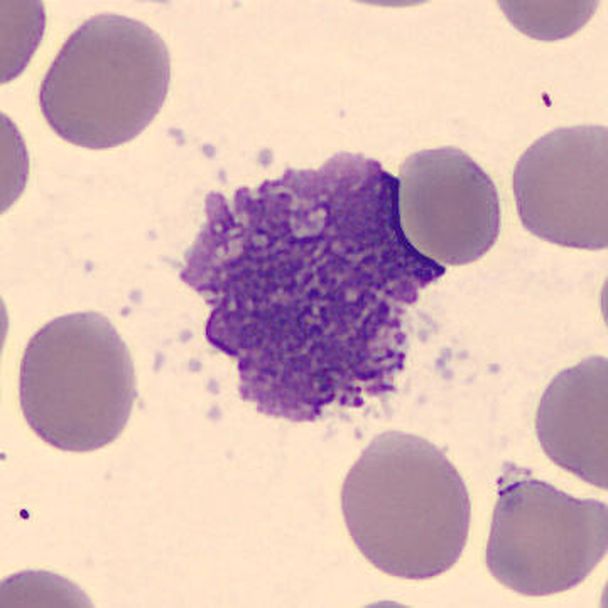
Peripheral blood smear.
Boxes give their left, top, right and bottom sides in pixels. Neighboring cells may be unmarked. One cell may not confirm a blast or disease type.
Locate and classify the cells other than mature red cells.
Lysed cell: left=179, top=152, right=441, bottom=426